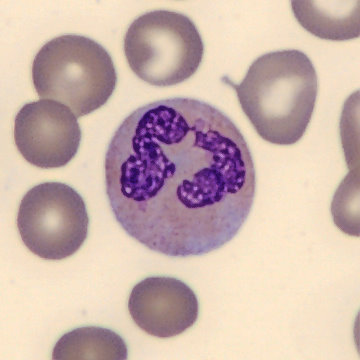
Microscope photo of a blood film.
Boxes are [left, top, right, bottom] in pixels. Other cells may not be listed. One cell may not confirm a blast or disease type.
[102, 94, 258, 258]: neutrophil